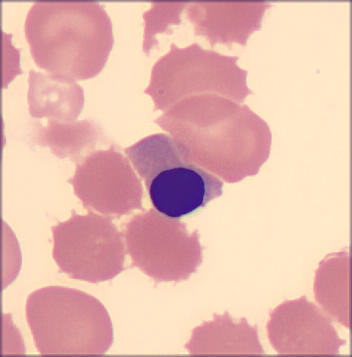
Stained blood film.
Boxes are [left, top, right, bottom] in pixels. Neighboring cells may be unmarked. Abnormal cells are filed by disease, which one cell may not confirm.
[123, 147, 211, 218]: erythroblast